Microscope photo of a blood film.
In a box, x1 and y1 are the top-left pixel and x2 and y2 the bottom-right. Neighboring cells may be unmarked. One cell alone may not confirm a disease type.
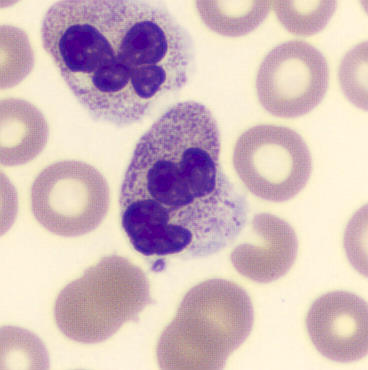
x1=117 y1=99 x2=243 y2=261: neutrophil